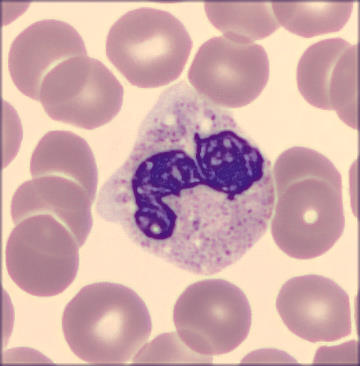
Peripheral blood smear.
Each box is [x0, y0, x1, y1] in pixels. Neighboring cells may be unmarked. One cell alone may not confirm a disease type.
[99, 82, 276, 278]: neutrophil